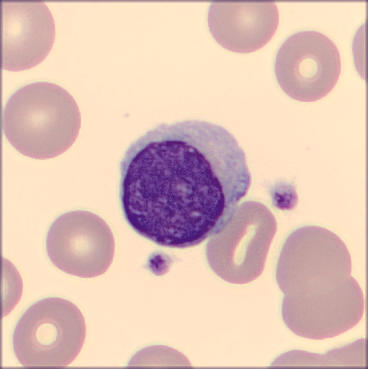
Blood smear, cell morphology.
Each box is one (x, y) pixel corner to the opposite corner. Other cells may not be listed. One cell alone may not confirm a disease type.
(116, 118) to (250, 248): chronic lymphocytic leukemia cell